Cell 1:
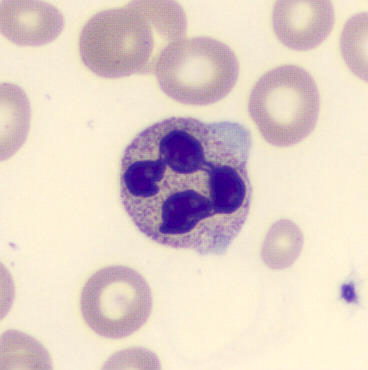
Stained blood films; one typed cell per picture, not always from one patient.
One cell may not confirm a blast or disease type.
Neutrophil.
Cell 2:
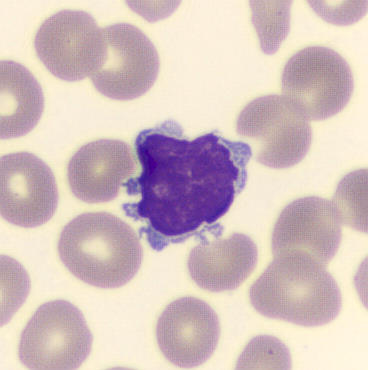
Lymphocyte.
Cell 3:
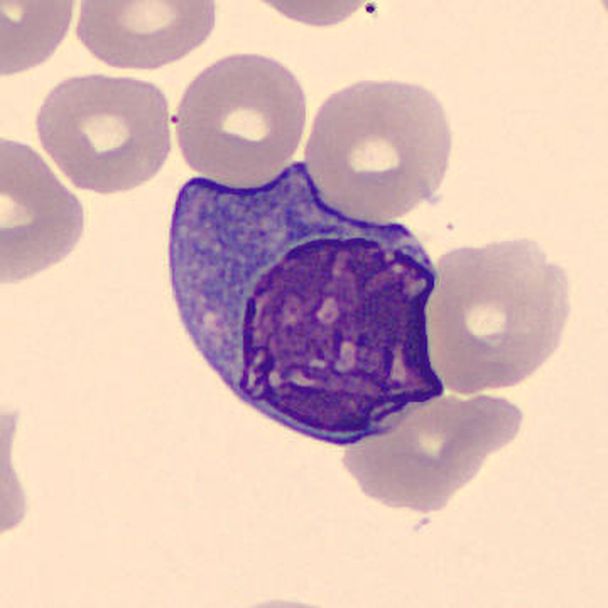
Hyperbasophilic/activated lymphocyte.
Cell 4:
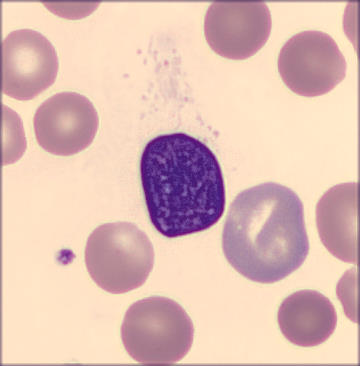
Lysed cell.
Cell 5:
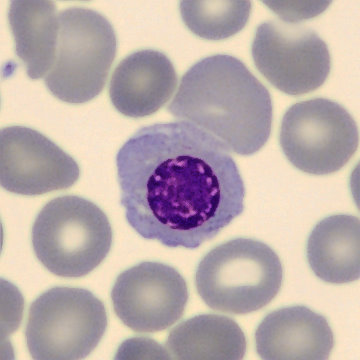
Erythroblast.
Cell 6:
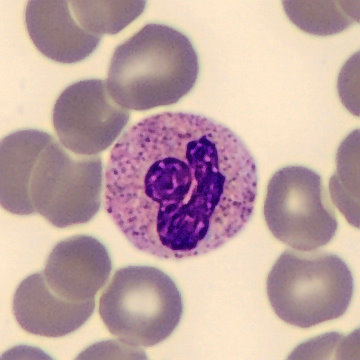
Neutrophil.
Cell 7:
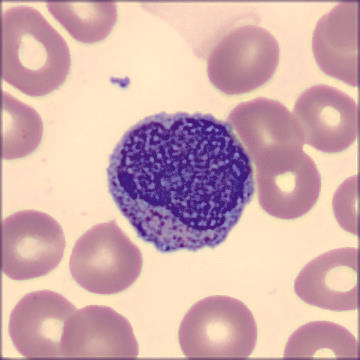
Acute promyelocytic leukemia (AML-M3) cell.
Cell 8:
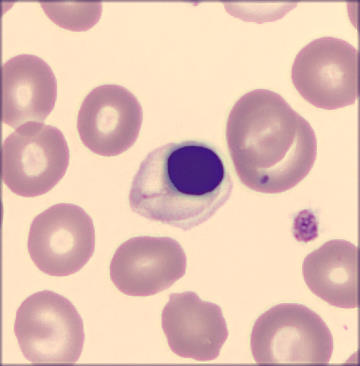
Erythroblast.